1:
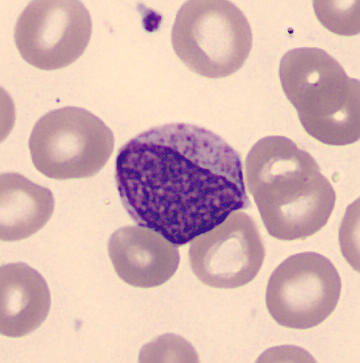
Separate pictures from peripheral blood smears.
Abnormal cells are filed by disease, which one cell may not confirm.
Myelocyte.
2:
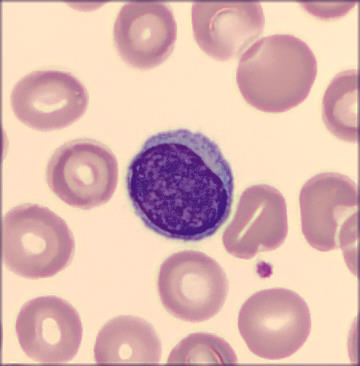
Lymphocyte.